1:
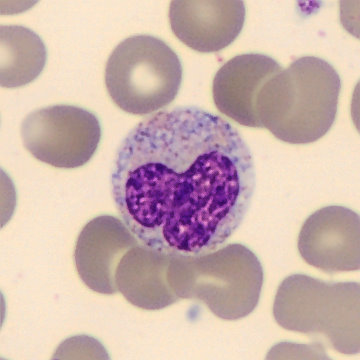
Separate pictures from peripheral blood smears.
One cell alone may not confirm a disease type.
Metamyelocyte.
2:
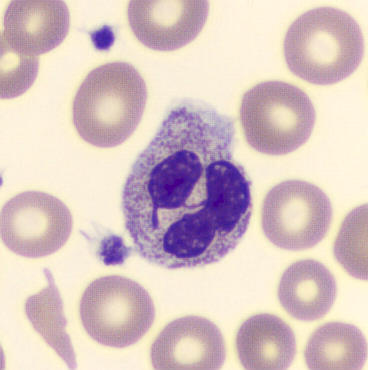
Neutrophil.
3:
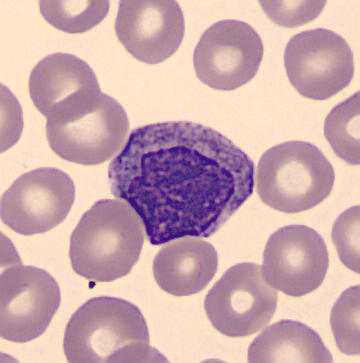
Myelocyte.